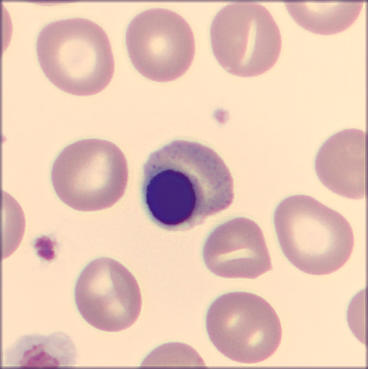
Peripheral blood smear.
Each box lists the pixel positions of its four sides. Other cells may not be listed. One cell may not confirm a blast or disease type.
left=140, top=136, right=234, bottom=230: erythroblast